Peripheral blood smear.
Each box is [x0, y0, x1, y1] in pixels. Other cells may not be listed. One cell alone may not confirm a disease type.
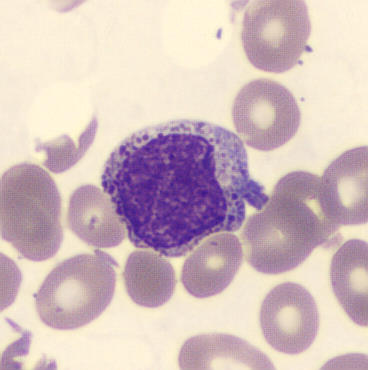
Myelocyte: [99, 117, 262, 259]